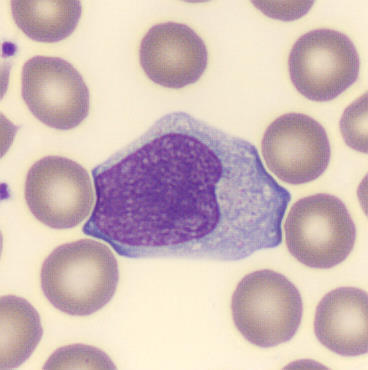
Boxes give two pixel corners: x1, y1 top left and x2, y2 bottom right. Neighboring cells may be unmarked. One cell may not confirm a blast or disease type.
Peripheral blood smear.
x1=79 y1=108 x2=293 y2=266: hyperbasophilic/activated lymphocyte